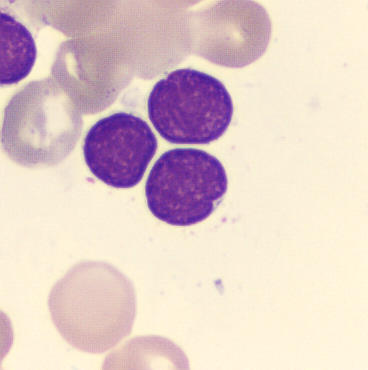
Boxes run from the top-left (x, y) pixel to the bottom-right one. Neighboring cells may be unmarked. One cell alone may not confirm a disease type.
Stained blood film.
(81, 110) to (157, 189): follicular lymphoma cell
(142, 144) to (232, 228): follicular lymphoma cell
(146, 66) to (236, 147): follicular lymphoma cell
3 cells are marked: follicular lymphoma cell (3).